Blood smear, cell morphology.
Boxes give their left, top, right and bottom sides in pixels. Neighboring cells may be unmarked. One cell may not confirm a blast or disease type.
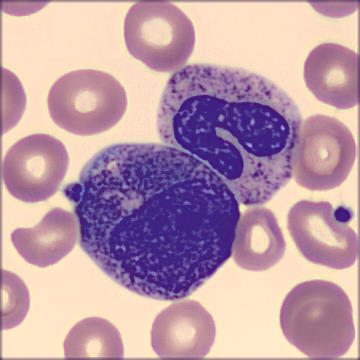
Promyelocyte: left=63, top=139, right=244, bottom=301